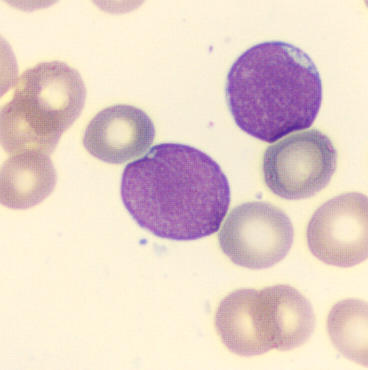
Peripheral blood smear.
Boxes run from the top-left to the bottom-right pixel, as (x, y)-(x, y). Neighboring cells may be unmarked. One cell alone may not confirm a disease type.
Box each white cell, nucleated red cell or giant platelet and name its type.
Lymphoblast: (118, 138)-(233, 243)
Lymphoblast: (224, 37)-(322, 144)